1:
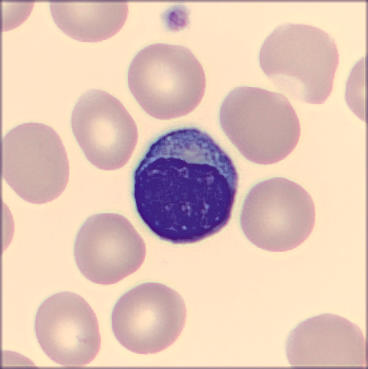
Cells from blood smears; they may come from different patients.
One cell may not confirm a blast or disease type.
Lymphocyte.
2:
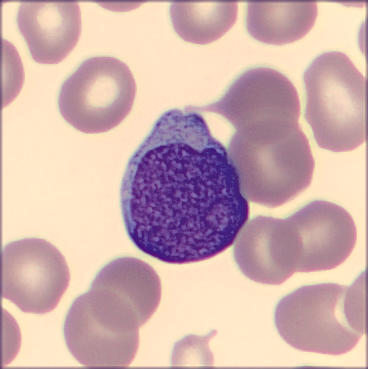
Myeloblast.
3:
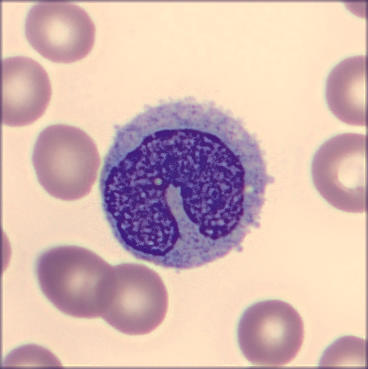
Monocyte.